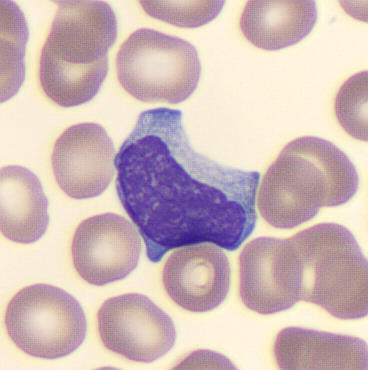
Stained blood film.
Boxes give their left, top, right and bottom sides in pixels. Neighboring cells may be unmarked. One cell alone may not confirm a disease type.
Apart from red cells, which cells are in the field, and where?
Hyperbasophilic/activated lymphocyte: left=112, top=105, right=261, bottom=264